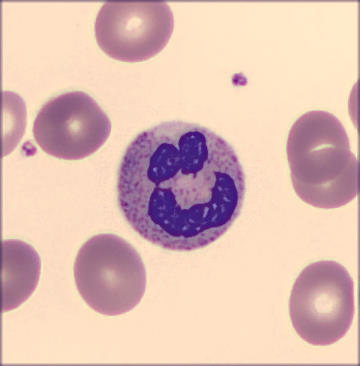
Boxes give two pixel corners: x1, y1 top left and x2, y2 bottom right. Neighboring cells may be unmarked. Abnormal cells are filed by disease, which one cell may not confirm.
Microscope photo of a blood film.
Neutrophil: x1=113 y1=118 x2=247 y2=254